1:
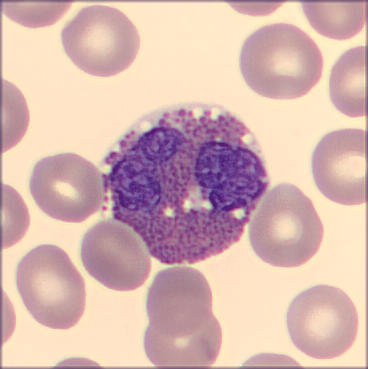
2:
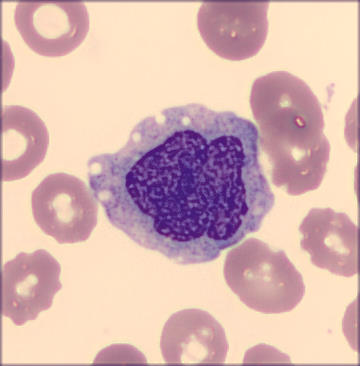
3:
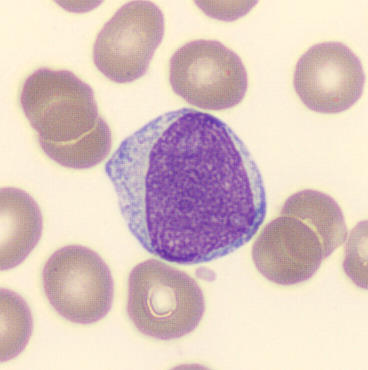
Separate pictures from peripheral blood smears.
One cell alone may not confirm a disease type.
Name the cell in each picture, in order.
1: eosinophil
2: monocyte
3: monoblast